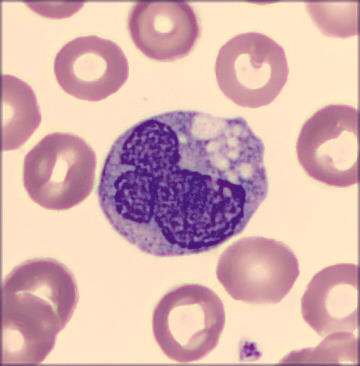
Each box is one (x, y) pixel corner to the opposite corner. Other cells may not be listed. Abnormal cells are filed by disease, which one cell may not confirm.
Microscope photo of a blood film.
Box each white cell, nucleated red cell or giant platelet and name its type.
Monocyte: (96, 105) to (269, 258)